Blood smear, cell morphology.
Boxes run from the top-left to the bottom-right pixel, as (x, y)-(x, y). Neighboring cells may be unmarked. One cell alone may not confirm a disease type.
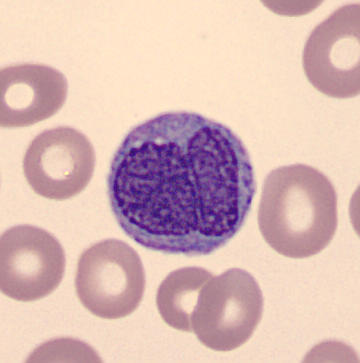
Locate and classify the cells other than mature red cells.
Monoblast: (105, 109)-(256, 257)